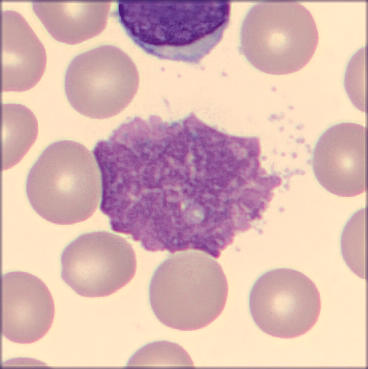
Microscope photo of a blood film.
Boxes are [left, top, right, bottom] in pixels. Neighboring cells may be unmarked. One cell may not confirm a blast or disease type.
[90, 112, 278, 261]: lysed cell